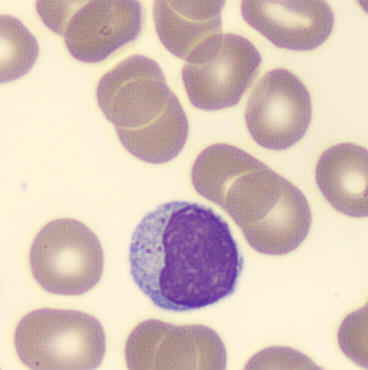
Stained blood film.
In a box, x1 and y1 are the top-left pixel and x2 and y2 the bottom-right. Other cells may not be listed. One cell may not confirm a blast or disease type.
x1=127 y1=197 x2=243 y2=314: large granular lymphocyte